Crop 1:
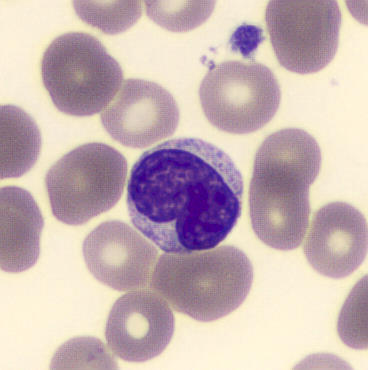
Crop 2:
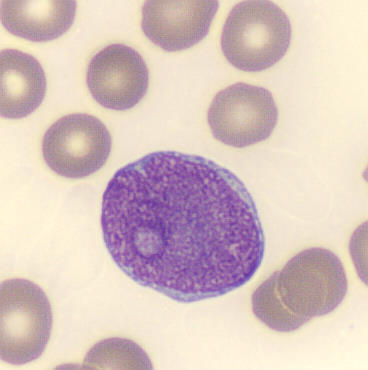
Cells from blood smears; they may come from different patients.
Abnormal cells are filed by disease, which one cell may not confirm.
Crop 1: metamyelocyte
Crop 2: undifferentiated blast